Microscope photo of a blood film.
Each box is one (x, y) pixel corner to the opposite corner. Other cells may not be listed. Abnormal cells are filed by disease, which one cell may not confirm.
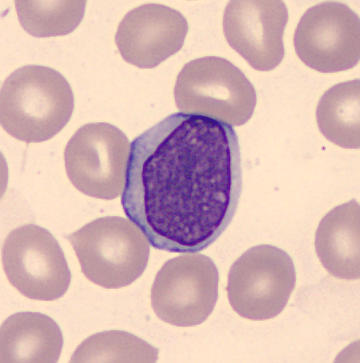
Large granular lymphocyte: (112, 99) to (234, 244)